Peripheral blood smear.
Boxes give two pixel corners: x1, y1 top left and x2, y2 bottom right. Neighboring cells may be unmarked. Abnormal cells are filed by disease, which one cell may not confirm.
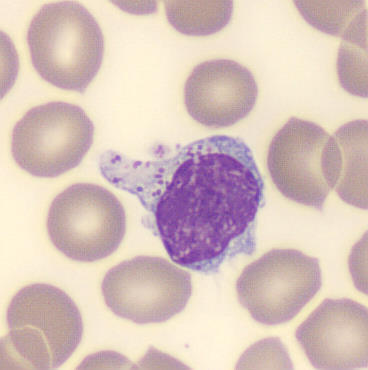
Large granular lymphocyte: x1=116 y1=130 x2=270 y2=277